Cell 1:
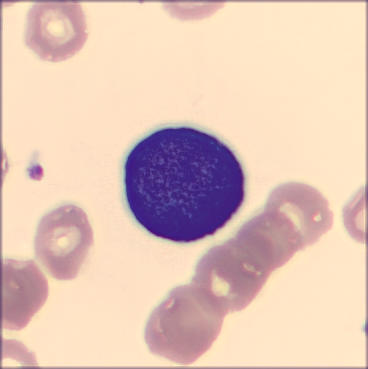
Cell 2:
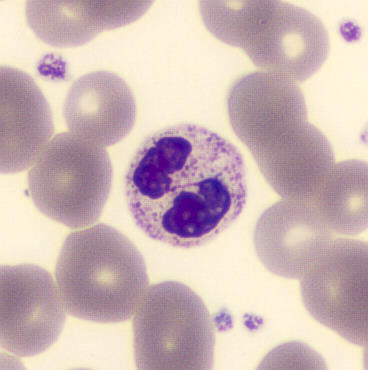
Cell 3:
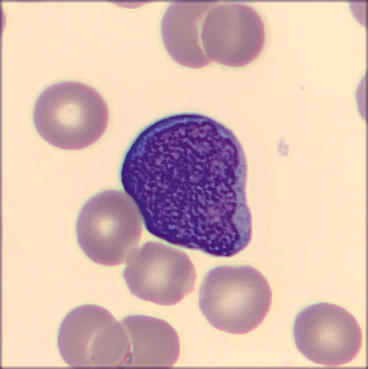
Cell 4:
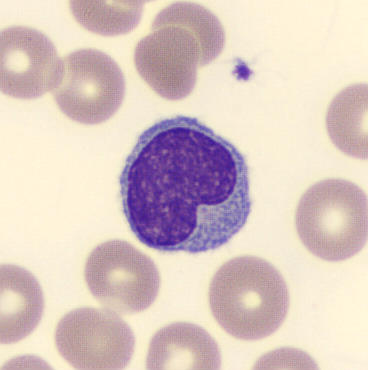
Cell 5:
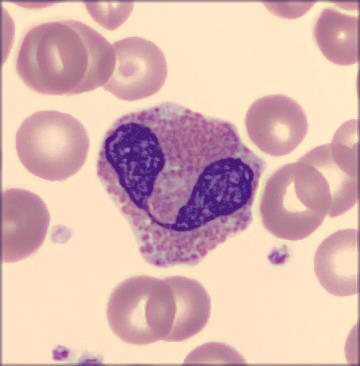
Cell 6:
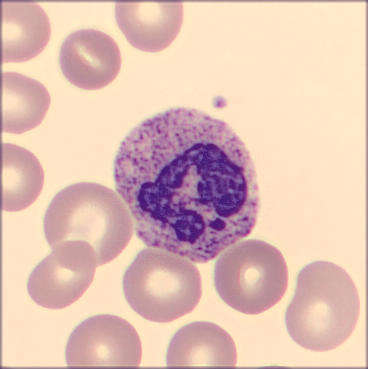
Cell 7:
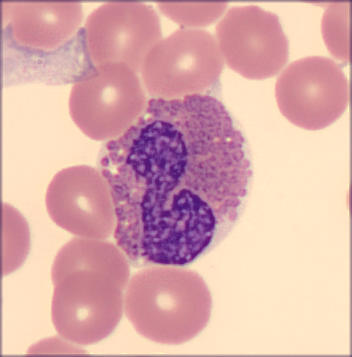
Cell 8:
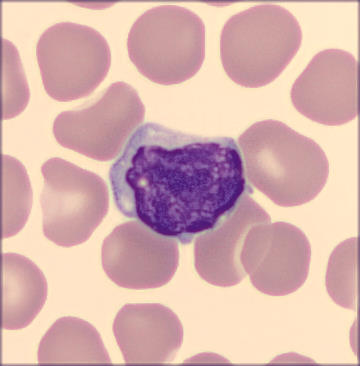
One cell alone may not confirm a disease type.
Separate pictures from peripheral blood smears.
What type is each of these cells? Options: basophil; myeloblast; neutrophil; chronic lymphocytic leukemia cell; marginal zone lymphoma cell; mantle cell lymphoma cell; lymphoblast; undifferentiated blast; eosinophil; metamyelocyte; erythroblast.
Cell 1: lymphoblast
Cell 2: neutrophil
Cell 3: myeloblast
Cell 4: marginal zone lymphoma cell
Cell 5: eosinophil
Cell 6: neutrophil
Cell 7: eosinophil
Cell 8: chronic lymphocytic leukemia cell